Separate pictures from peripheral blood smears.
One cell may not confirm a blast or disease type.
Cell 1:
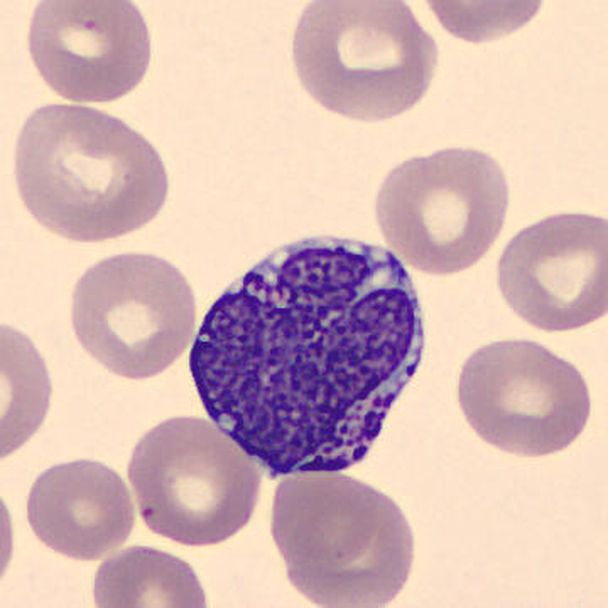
Myeloblast.
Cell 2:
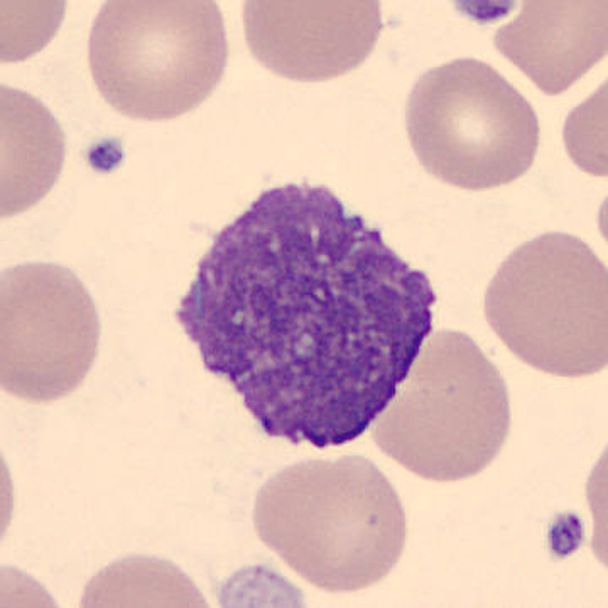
Lysed cell.
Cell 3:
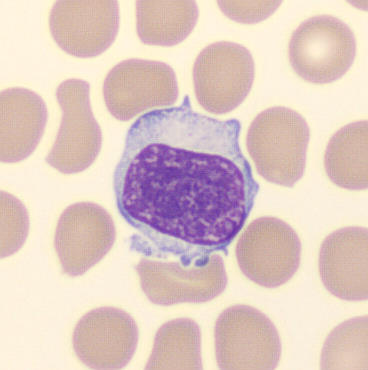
Hyperbasophilic/activated lymphocyte.
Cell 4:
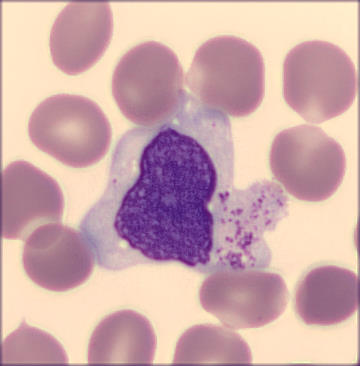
Large granular lymphocyte.
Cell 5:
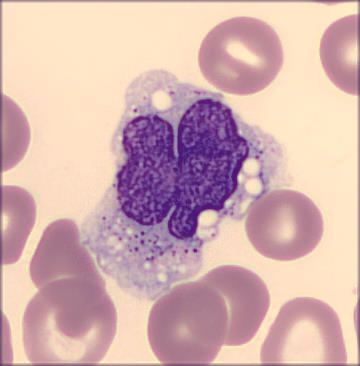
Monocyte.
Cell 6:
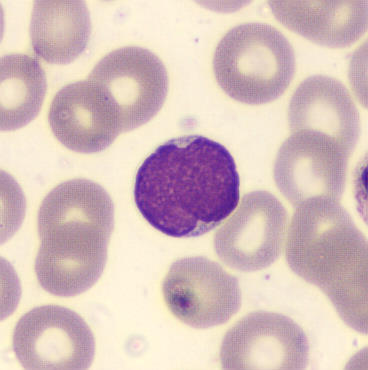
Mantle cell lymphoma cell.